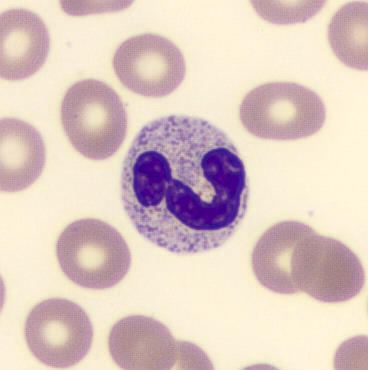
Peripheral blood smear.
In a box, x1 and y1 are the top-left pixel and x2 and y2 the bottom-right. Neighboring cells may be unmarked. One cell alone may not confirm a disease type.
x1=119 y1=110 x2=253 y2=257: neutrophil